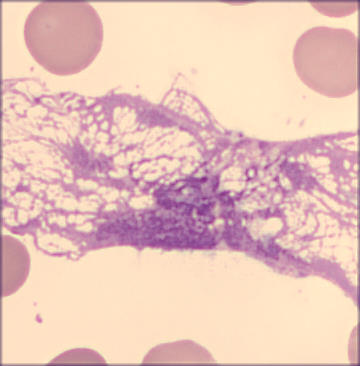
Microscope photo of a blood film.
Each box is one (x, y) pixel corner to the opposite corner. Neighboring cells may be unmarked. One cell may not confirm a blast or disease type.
Lysed cell: (15, 83) to (341, 297)